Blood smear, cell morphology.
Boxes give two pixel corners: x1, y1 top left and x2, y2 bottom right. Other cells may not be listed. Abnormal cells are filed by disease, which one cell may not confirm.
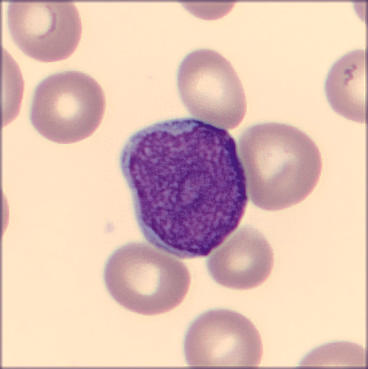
Lymphoblast: x1=118 y1=116 x2=249 y2=259